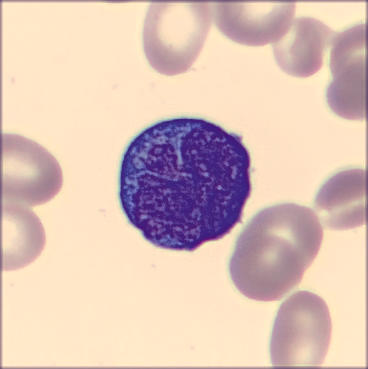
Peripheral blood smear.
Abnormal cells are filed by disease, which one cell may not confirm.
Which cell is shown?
Acute promyelocytic leukemia (AML-M3) cell.